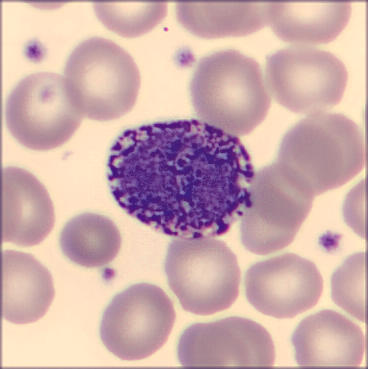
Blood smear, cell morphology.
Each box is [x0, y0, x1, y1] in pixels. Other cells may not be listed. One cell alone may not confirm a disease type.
Basophil: [103, 115, 253, 239]